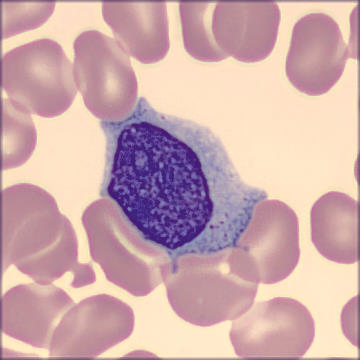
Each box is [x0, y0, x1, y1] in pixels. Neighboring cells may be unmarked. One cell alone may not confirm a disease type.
Blood smear, cell morphology.
Large granular lymphocyte: [99, 99, 252, 269]